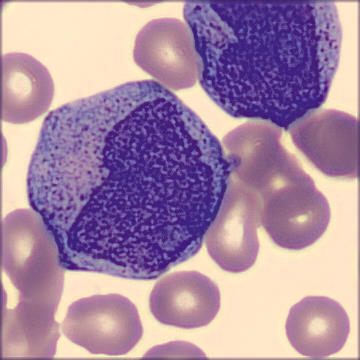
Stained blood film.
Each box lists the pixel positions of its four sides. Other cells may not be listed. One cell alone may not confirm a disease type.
left=27, top=79, right=227, bottom=280: acute promyelocytic leukemia (AML-M3) cell
left=180, top=0, right=334, bottom=140: acute promyelocytic leukemia (AML-M3) cell